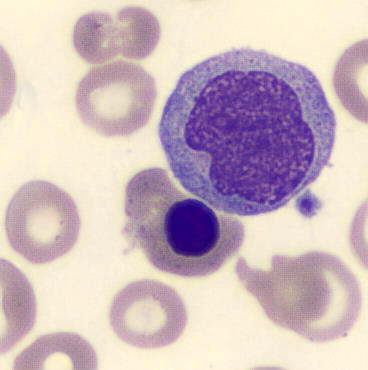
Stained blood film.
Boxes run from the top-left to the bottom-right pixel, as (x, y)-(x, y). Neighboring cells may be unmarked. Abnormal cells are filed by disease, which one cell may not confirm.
(138, 198)-(244, 277): erythroblast